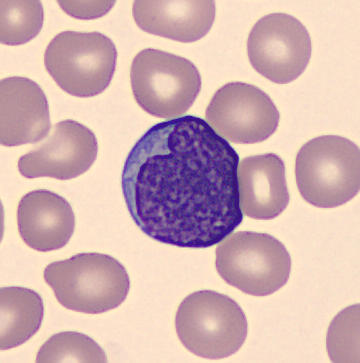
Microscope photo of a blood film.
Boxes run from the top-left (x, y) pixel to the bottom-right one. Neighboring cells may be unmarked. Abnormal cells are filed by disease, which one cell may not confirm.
(120, 114) to (243, 250): lymphoblast